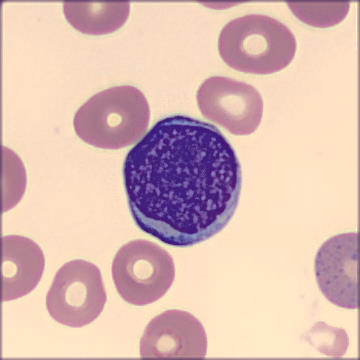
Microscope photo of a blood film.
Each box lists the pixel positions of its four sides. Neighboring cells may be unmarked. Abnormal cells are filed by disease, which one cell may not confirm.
Lymphoblast: left=121, top=113, right=244, bottom=248